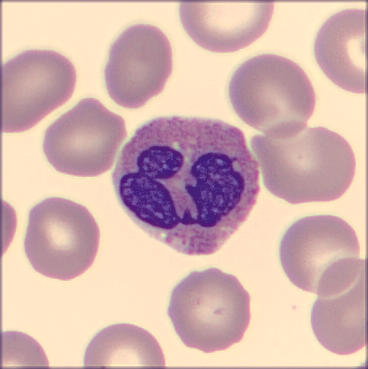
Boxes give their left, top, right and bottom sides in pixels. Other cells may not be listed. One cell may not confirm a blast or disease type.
Stained blood film.
left=112, top=114, right=260, bottom=259: eosinophil